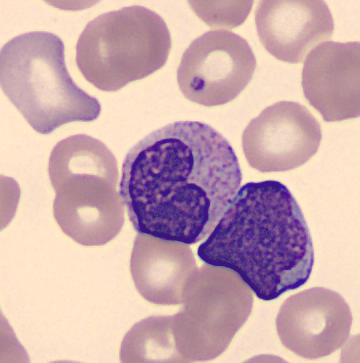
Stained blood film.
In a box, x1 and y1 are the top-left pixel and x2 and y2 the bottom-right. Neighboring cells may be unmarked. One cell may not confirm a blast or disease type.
x1=118 y1=119 x2=242 y2=245: metamyelocyte
x1=181 y1=166 x2=302 y2=313: undifferentiated blast